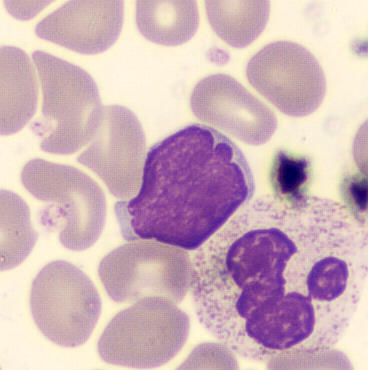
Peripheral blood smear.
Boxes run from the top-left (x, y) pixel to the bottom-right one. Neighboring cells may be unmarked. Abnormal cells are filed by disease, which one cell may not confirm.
Mantle cell lymphoma cell: (122, 123) to (254, 250)
Neutrophil: (193, 172) to (362, 364)